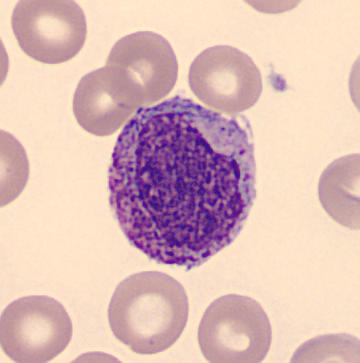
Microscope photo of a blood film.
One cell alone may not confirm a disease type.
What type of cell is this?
Myelocyte.